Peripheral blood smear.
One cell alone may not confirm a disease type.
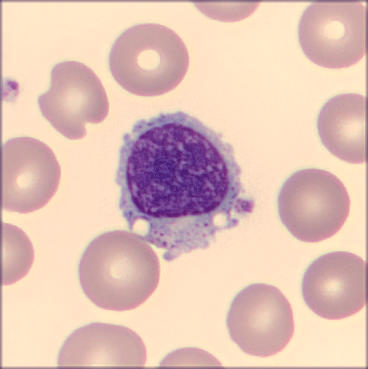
Large granular lymphocyte.